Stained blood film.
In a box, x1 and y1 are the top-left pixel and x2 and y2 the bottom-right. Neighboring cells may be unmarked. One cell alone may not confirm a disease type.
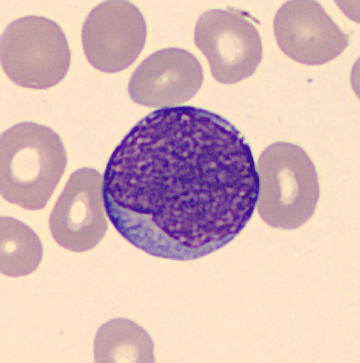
Lymphoblast: x1=112 y1=103 x2=240 y2=240